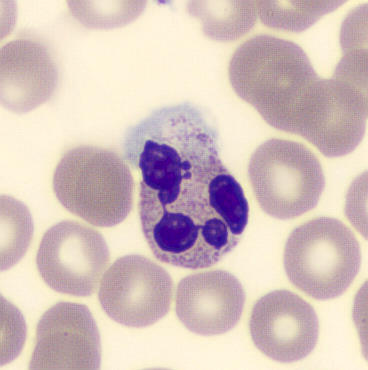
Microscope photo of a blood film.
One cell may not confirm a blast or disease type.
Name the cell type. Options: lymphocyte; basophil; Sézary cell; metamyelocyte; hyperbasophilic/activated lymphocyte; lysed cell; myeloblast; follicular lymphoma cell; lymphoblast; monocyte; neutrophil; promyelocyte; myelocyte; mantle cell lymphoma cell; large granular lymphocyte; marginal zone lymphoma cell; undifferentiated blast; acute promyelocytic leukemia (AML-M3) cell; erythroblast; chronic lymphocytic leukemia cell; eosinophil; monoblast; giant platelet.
Neutrophil.